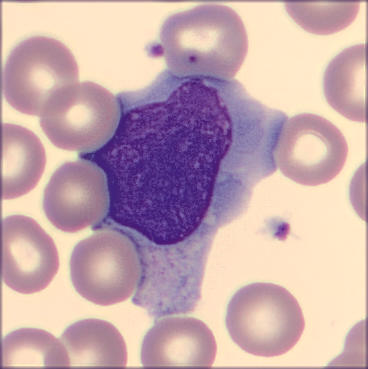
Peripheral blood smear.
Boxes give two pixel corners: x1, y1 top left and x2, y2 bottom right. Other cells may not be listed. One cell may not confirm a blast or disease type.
x1=80 y1=64 x2=281 y2=318: hyperbasophilic/activated lymphocyte